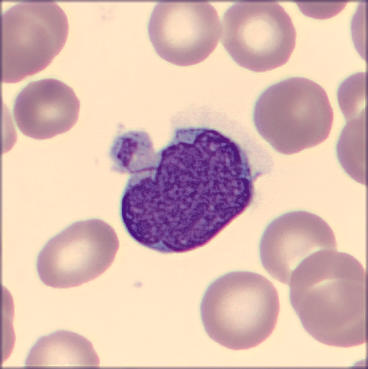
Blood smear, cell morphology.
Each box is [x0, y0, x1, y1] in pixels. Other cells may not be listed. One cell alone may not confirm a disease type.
Lymphoblast: [119, 124, 256, 255]